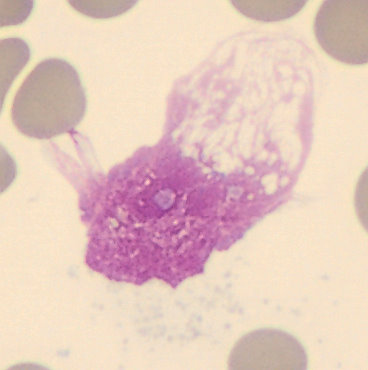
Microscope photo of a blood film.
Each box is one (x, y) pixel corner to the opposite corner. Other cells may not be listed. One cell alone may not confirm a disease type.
Lysed cell: (64, 21) to (321, 286)